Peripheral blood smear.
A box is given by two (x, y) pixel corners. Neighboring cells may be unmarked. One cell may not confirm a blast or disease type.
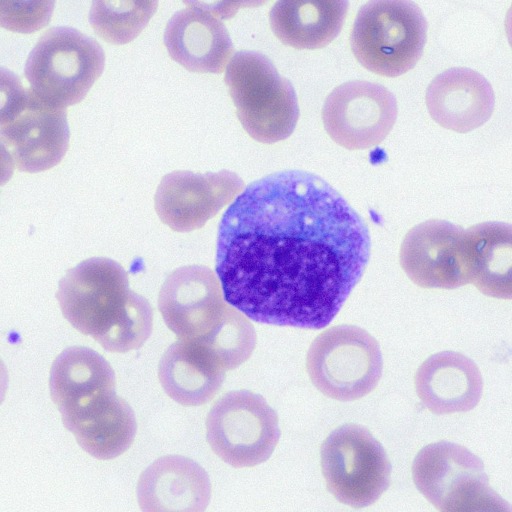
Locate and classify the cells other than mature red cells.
Promyelocyte: (210, 164)-(374, 331)